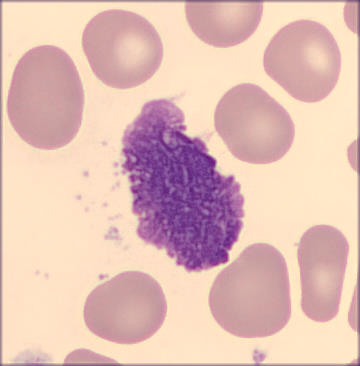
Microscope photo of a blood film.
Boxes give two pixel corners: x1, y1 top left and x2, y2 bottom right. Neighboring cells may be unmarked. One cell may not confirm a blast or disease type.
Lysed cell: x1=121 y1=101 x2=246 y2=272